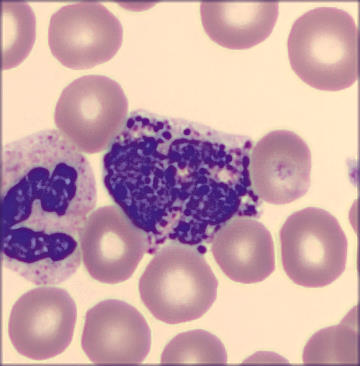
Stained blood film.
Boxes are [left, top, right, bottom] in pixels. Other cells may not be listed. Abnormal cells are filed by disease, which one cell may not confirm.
Basophil: [99, 107, 256, 250]